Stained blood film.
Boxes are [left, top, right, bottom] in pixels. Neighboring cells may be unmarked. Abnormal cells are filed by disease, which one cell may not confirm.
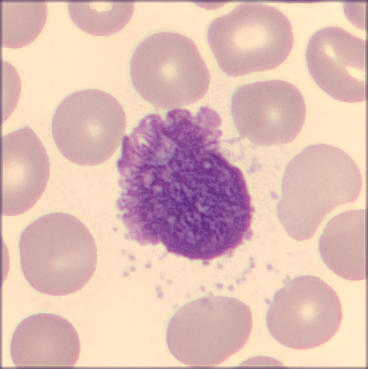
[114, 104, 252, 261]: lysed cell